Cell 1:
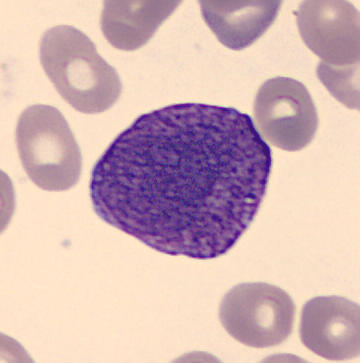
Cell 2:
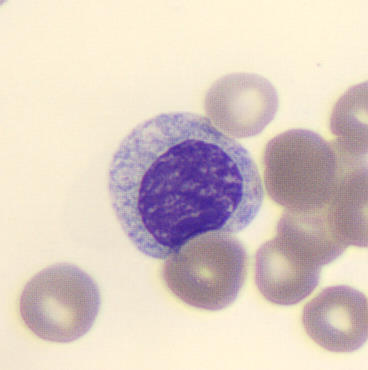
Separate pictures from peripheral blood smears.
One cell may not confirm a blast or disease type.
Cell 1: acute promyelocytic leukemia (AML-M3) cell
Cell 2: myelocyte